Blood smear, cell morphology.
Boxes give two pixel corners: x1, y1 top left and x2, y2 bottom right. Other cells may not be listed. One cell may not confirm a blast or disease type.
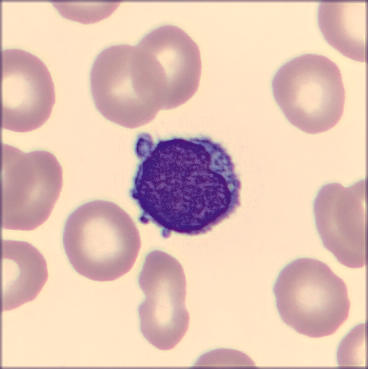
Chronic lymphocytic leukemia cell: x1=129 y1=131 x2=242 y2=237